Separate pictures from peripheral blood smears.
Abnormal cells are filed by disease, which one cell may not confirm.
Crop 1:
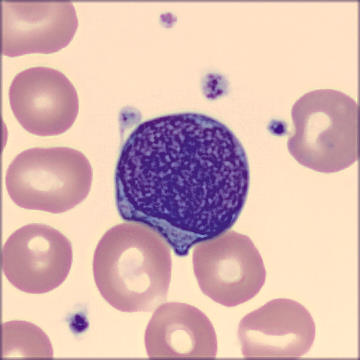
Myeloblast.
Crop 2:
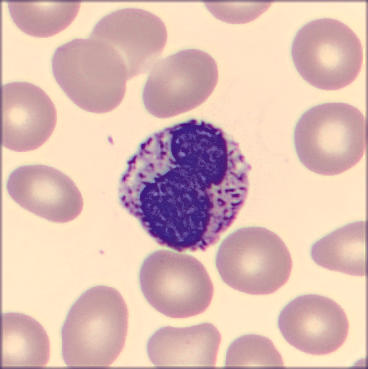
Basophil.